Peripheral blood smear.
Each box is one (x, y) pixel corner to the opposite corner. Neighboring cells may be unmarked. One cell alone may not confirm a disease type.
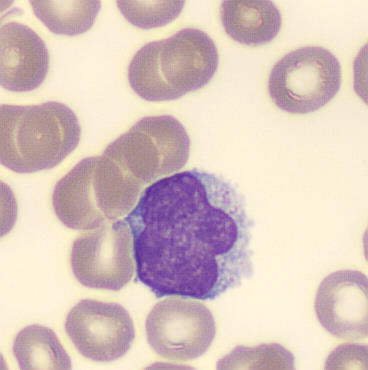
(125, 163) to (256, 305): large granular lymphocyte